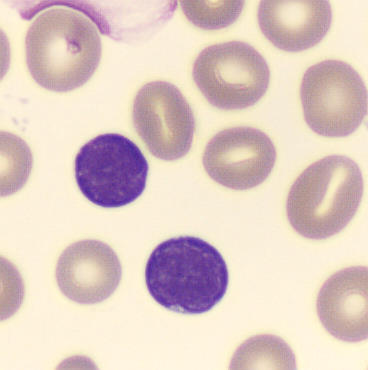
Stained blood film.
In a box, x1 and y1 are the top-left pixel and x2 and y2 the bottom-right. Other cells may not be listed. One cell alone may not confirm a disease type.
Follicular lymphoma cell: x1=72 y1=131 x2=150 y2=209
Follicular lymphoma cell: x1=142 y1=233 x2=231 y2=315